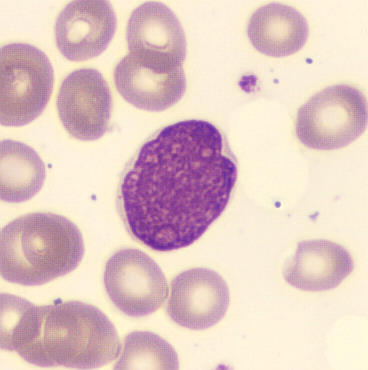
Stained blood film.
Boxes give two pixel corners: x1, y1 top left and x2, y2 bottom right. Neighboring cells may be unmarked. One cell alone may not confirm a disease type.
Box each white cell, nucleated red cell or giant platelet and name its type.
Lymphoblast: x1=115 y1=116 x2=241 y2=253